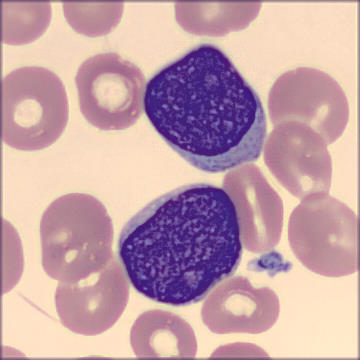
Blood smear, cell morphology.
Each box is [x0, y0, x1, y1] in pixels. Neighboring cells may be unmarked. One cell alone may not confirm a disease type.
Undifferentiated blast: [118, 183, 242, 307]
Undifferentiated blast: [142, 43, 267, 174]